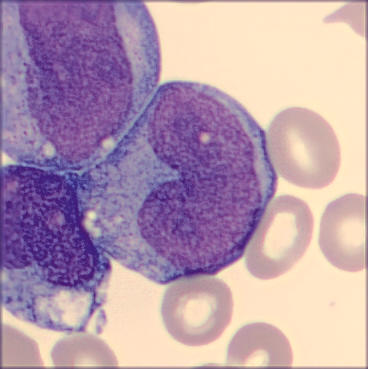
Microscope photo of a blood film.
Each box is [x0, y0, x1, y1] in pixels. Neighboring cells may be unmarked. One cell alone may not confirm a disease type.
[0, 0, 166, 145]: monoblast
[93, 79, 279, 281]: monoblast